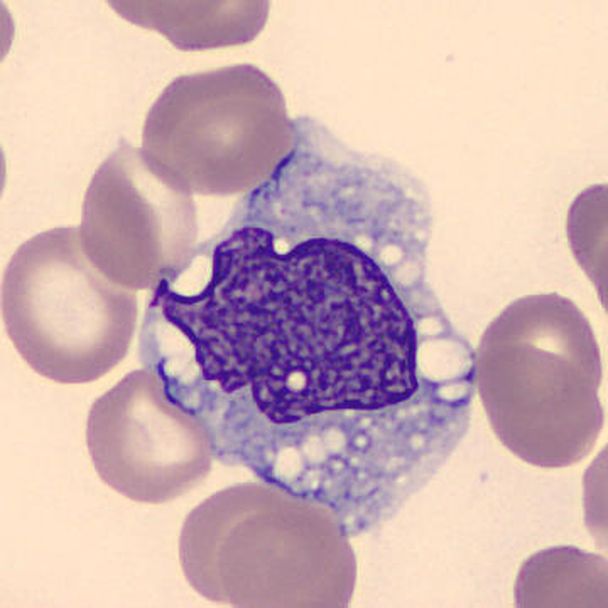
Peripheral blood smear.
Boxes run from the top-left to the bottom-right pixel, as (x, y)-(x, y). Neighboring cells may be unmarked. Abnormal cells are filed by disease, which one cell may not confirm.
(144, 110)-(475, 537): monocyte